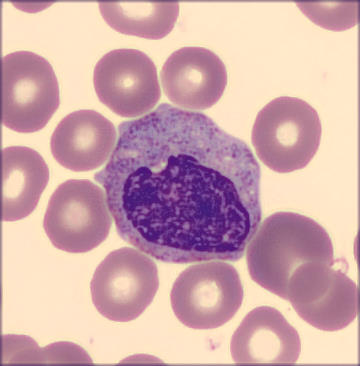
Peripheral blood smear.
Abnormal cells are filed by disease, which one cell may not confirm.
Myelocyte.